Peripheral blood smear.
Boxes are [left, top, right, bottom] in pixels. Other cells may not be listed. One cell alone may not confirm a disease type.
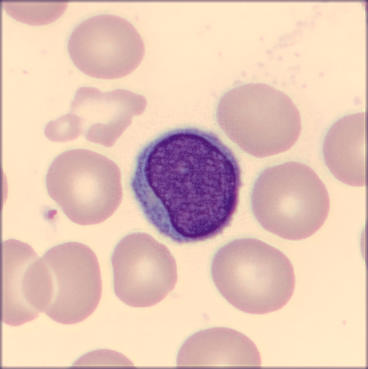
Lymphocyte: [129, 124, 242, 243]